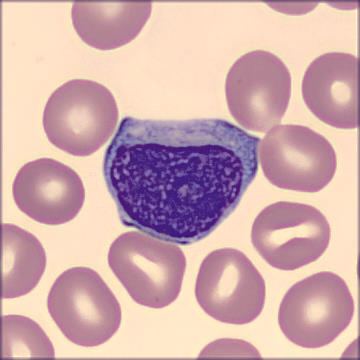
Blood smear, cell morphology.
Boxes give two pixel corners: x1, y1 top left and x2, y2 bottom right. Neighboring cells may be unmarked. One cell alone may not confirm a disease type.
Chronic lymphocytic leukemia cell: x1=103 y1=114 x2=261 y2=245